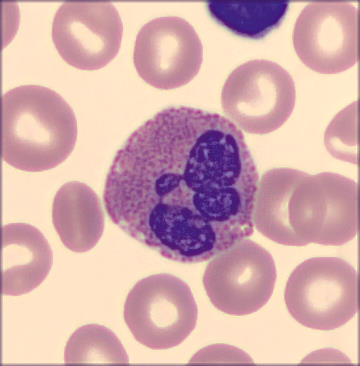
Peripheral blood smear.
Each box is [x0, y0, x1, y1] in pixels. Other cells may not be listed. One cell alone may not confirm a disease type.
Eosinophil: [102, 105, 259, 265]